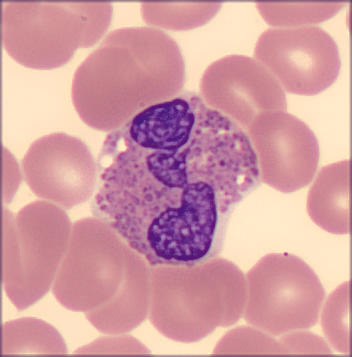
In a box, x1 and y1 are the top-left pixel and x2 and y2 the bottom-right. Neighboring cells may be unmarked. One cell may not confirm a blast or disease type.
Peripheral blood smear.
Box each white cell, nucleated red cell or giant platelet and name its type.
Eosinophil: x1=91 y1=93 x2=259 y2=268